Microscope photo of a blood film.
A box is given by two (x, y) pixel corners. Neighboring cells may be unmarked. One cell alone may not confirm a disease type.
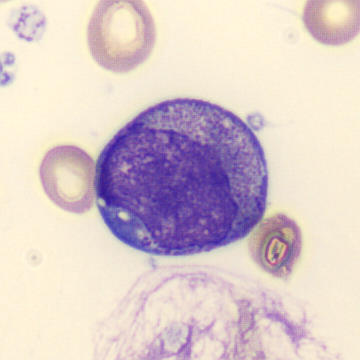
Promyelocyte: (91, 92)-(272, 259)